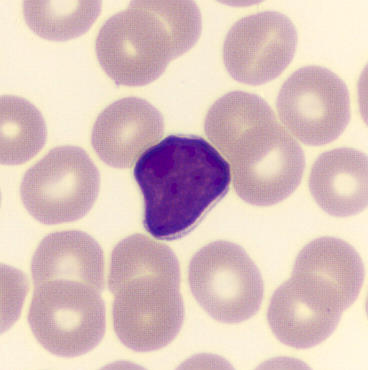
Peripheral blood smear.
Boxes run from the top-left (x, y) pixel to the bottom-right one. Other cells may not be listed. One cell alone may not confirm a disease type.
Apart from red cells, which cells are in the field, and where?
Follicular lymphoma cell: (132, 133) to (231, 239)